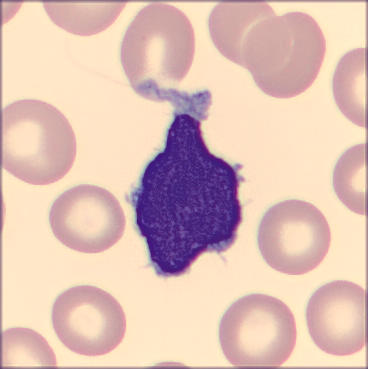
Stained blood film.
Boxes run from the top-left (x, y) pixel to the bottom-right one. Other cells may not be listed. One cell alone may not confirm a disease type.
(128, 98) to (243, 281): Sézary cell